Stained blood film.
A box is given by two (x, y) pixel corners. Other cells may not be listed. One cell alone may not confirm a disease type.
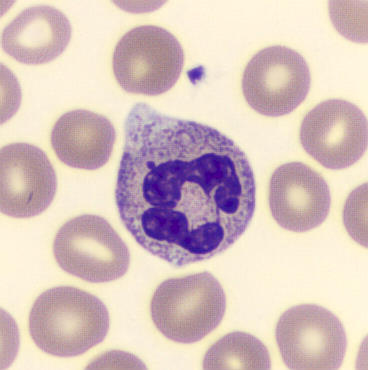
Neutrophil: (113, 106)-(260, 269)